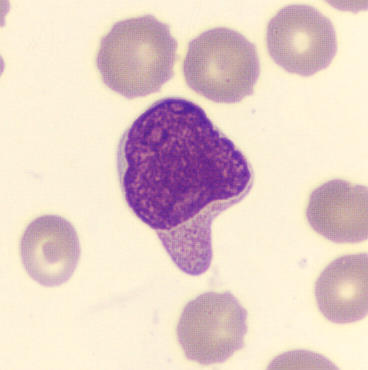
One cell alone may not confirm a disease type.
Microscope photo of a blood film.
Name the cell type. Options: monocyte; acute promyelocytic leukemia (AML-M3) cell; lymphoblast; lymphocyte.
The cell is an acute promyelocytic leukemia (AML-M3) cell.